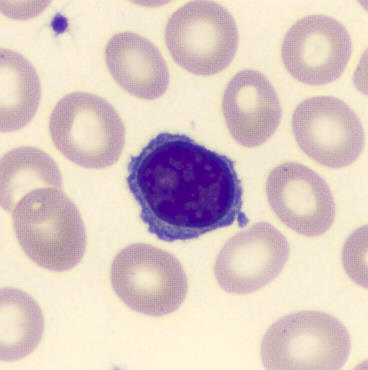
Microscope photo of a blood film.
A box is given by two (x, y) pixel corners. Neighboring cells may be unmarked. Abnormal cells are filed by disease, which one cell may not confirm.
Lymphocyte: (125, 128)-(245, 243)